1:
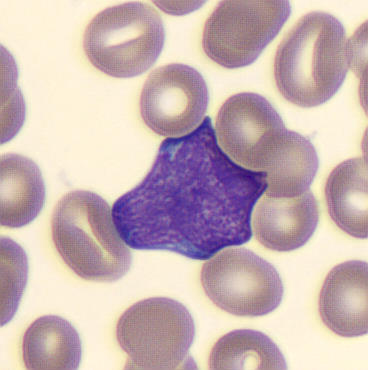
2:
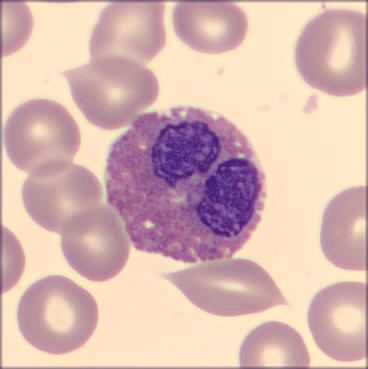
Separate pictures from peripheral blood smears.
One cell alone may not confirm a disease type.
1: myeloblast
2: eosinophil